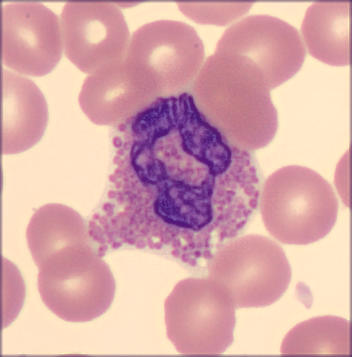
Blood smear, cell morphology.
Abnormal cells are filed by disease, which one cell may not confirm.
The cell is an eosinophil.